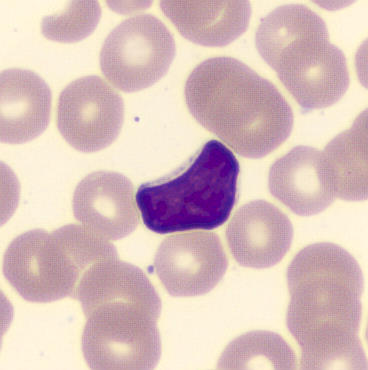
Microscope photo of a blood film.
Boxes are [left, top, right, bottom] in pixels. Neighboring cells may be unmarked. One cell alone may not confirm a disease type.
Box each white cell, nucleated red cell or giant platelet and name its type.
Follicular lymphoma cell: [135, 136, 242, 236]